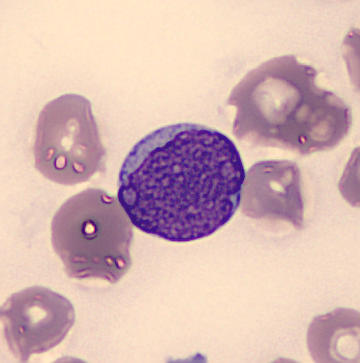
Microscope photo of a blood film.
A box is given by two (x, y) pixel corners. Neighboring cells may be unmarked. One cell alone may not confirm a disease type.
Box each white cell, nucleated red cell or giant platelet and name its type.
Myeloblast: (117, 120)-(247, 245)